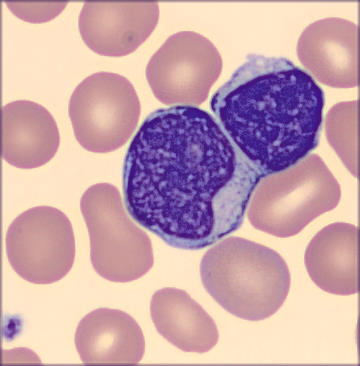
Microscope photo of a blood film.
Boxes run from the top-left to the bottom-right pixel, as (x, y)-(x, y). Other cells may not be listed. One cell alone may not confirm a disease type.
Follicular lymphoma cell: (120, 102)-(254, 252)
Follicular lymphoma cell: (212, 53)-(323, 174)